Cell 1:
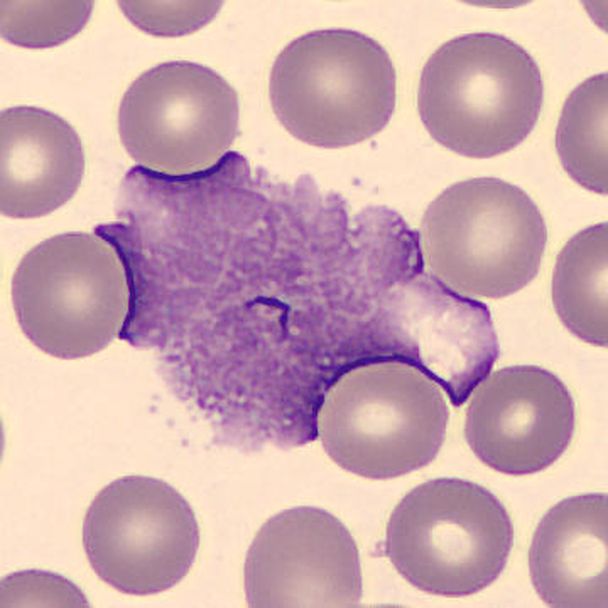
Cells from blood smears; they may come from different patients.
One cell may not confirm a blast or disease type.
Lysed cell.
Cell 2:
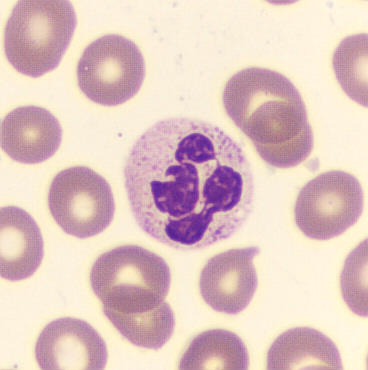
Neutrophil.